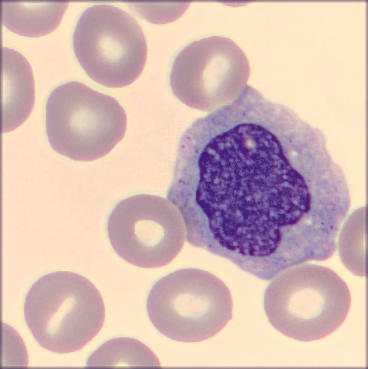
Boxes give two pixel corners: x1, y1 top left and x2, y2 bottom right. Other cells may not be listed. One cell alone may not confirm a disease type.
Microscope photo of a blood film.
Monocyte: x1=165 y1=88 x2=347 y2=281